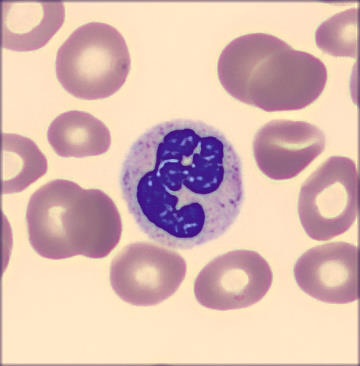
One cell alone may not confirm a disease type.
Stained blood film.
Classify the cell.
Neutrophil.